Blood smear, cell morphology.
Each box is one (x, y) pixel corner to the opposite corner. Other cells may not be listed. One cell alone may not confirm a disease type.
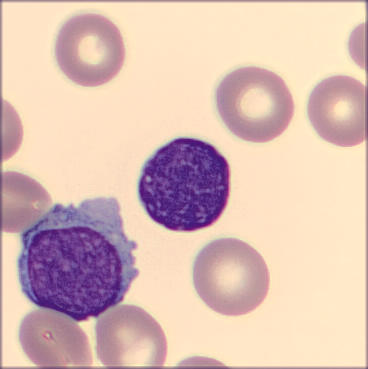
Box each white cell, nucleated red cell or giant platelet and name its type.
Lymphocyte: (16, 197) to (137, 323)
Lymphoblast: (135, 134) to (231, 233)